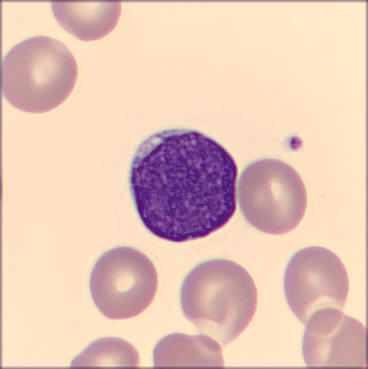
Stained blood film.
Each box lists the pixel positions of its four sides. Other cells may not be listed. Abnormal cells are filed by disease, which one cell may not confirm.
left=128, top=125, right=238, bottom=243: lymphoblast